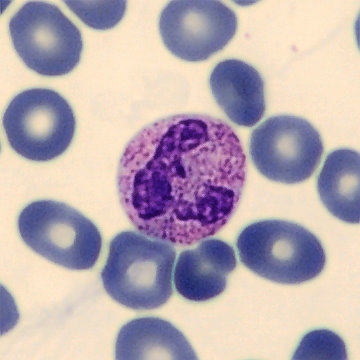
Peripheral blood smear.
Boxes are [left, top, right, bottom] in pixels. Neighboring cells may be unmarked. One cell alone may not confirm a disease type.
[114, 111, 251, 247]: neutrophil